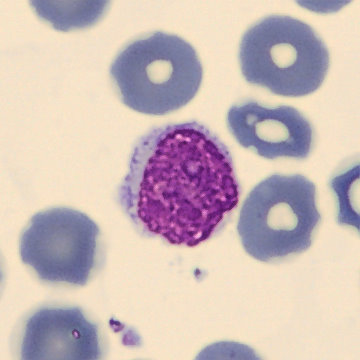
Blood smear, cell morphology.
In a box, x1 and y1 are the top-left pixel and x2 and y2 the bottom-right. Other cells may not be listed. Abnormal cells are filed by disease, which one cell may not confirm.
Chronic lymphocytic leukemia cell: x1=117 y1=119 x2=242 y2=249